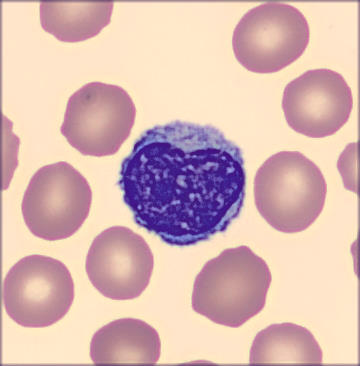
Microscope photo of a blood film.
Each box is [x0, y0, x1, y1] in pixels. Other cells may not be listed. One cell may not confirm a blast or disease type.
Lymphocyte: [117, 117, 249, 248]